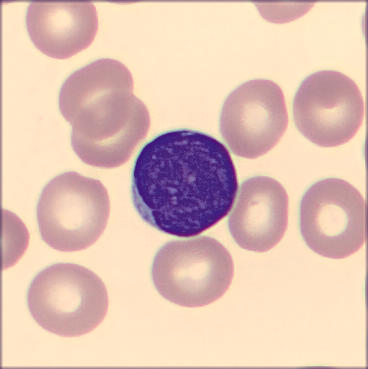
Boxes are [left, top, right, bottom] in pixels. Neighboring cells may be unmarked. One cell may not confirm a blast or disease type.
Stained blood film.
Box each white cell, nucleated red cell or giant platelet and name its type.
Lymphoblast: [130, 126, 239, 238]